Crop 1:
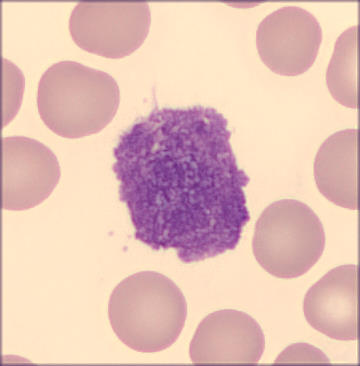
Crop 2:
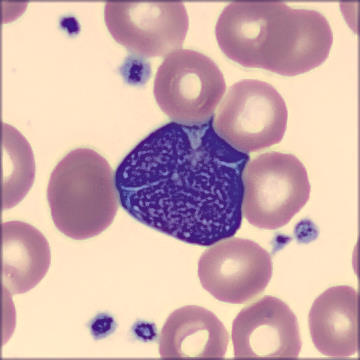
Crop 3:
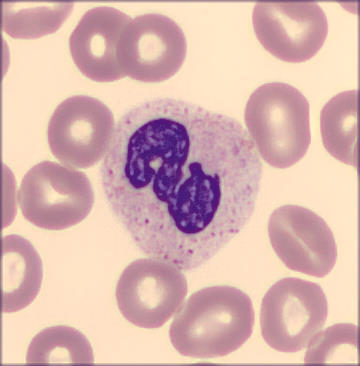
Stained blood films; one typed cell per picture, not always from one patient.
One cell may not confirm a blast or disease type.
Crop 1: lysed cell
Crop 2: myeloblast
Crop 3: neutrophil